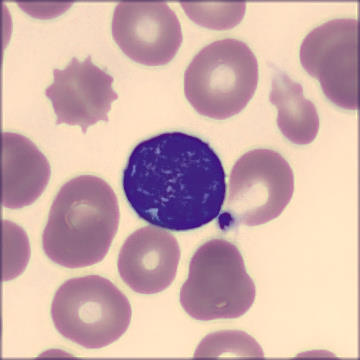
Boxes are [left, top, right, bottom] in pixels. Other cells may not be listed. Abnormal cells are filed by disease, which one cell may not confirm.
Peripheral blood smear.
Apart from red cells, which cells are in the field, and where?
Undifferentiated blast: [121, 129, 227, 232]